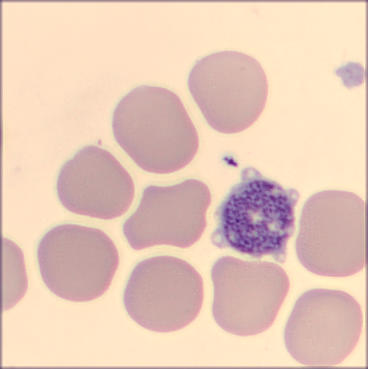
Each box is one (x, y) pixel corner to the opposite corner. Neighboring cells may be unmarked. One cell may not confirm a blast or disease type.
Blood smear, cell morphology.
Giant platelet: (210, 164) to (298, 261)